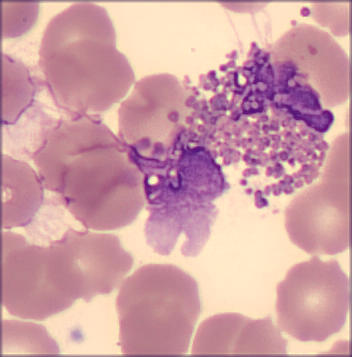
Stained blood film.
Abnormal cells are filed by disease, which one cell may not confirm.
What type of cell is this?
Eosinophil.